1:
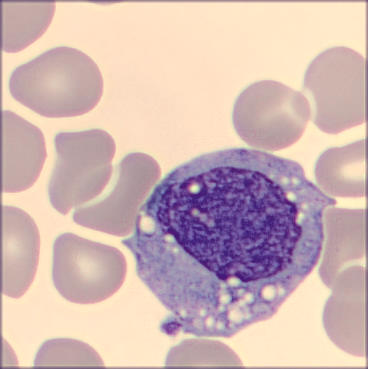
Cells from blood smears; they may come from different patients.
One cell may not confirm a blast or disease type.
Monocyte.
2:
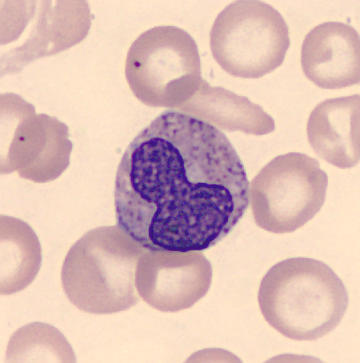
Metamyelocyte.
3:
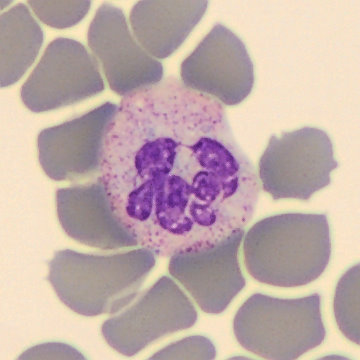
Neutrophil.
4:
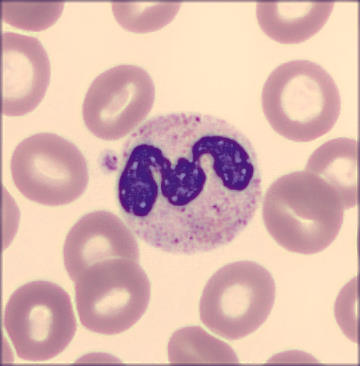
Neutrophil.
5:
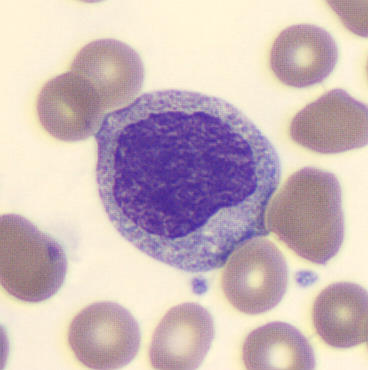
Promyelocyte.
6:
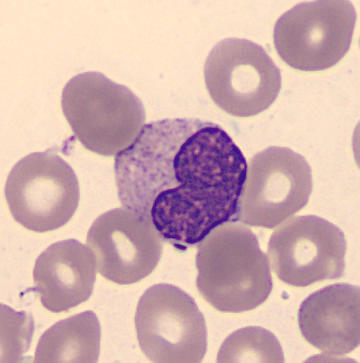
Metamyelocyte.
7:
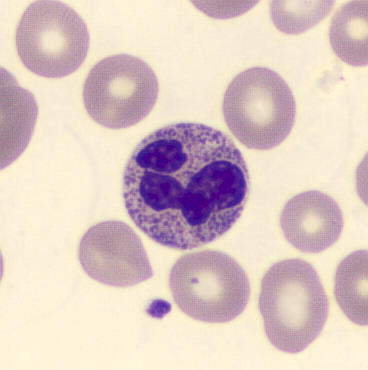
Neutrophil.
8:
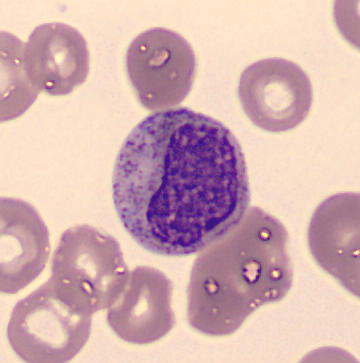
Metamyelocyte.